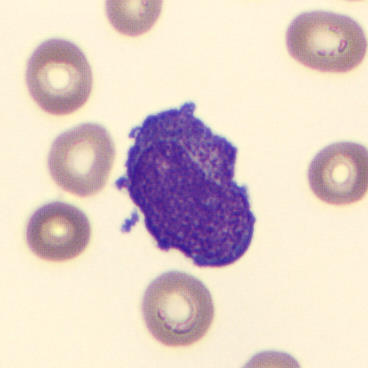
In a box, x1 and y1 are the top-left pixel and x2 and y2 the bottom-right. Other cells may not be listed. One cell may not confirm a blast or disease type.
Blood smear, cell morphology.
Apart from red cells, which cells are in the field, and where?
Acute promyelocytic leukemia (AML-M3) cell: x1=117 y1=101 x2=260 y2=270